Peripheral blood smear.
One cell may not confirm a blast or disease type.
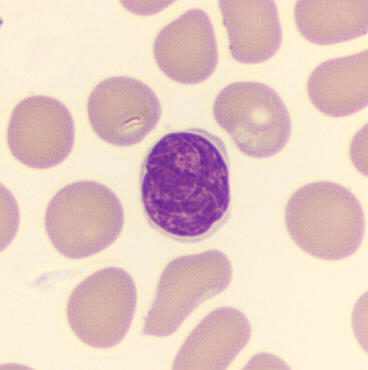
This is a Sézary cell.